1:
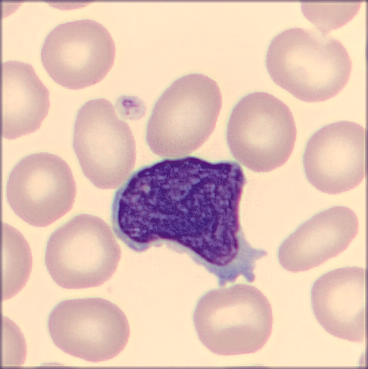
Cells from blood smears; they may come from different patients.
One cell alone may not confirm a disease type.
Sézary cell.
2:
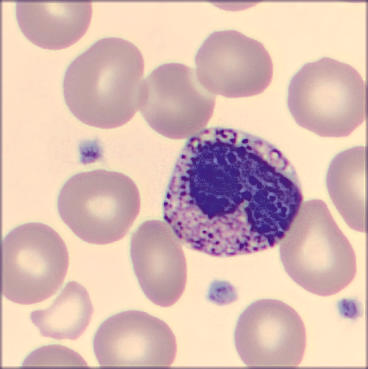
Basophil.
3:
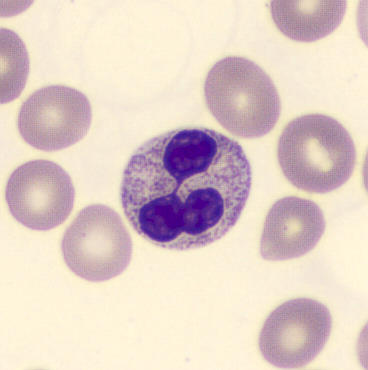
Neutrophil.
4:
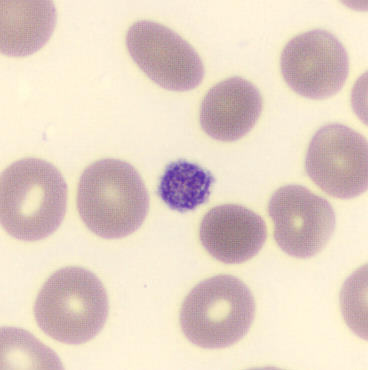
Giant platelet.
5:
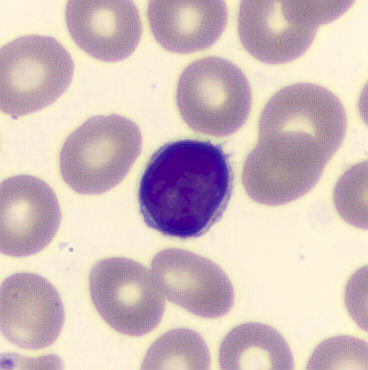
Chronic lymphocytic leukemia cell.
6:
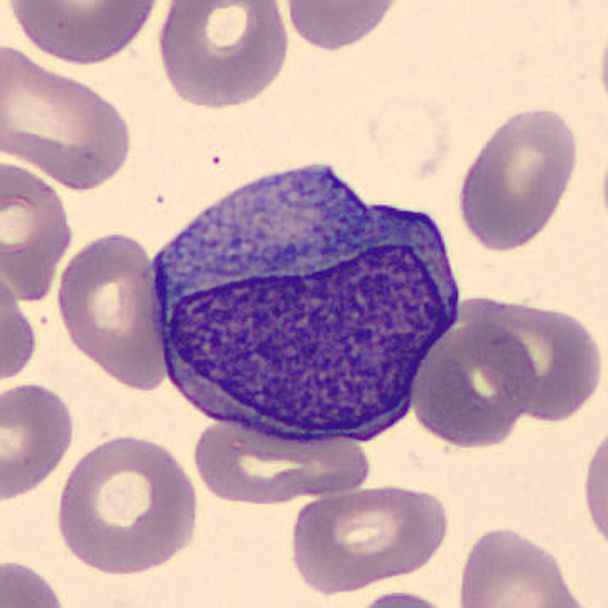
Promyelocyte.